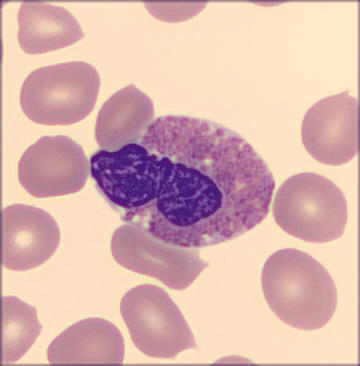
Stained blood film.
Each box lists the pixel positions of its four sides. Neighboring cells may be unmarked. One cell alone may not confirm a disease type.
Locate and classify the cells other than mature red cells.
Eosinophil: left=91, top=113, right=274, bottom=250